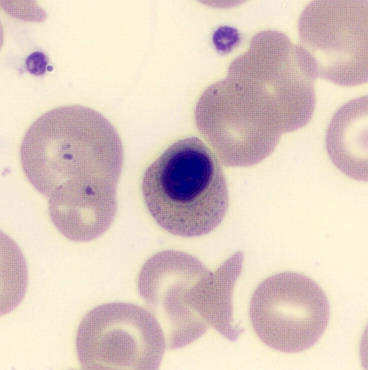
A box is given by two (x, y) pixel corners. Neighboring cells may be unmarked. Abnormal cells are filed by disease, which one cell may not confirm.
Stained blood film.
(141, 136)-(230, 239): erythroblast